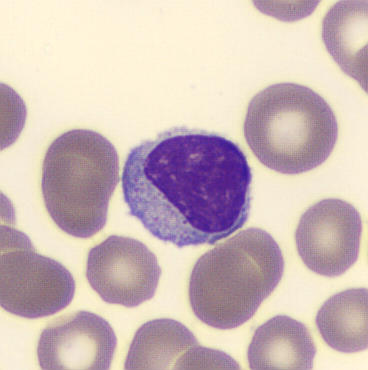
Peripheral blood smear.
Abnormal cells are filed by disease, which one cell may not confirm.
This is a lymphocyte.